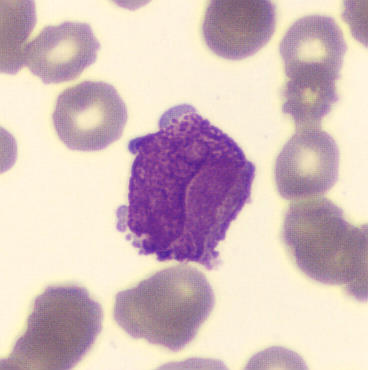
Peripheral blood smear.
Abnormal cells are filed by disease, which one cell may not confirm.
Cell type: acute promyelocytic leukemia (AML-M3) cell.